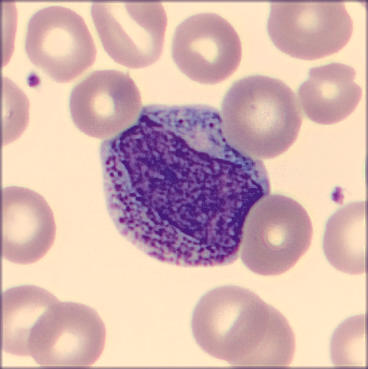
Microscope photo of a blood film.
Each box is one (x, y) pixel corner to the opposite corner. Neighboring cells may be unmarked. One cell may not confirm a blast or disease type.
Myelocyte: (97, 102) to (268, 270)